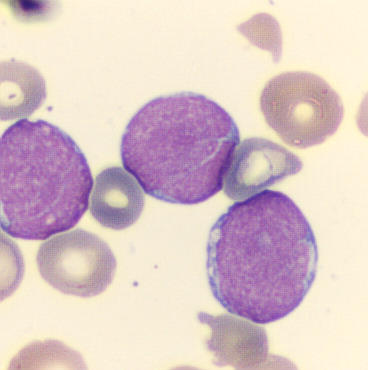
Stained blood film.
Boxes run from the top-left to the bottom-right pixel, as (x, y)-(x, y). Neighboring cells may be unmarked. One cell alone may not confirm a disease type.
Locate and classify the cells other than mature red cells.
Lymphoblast: (0, 118)-(94, 241)
Lymphoblast: (120, 89)-(241, 207)
Lymphoblast: (202, 189)-(321, 325)
3 cells are marked: lymphoblast (3).